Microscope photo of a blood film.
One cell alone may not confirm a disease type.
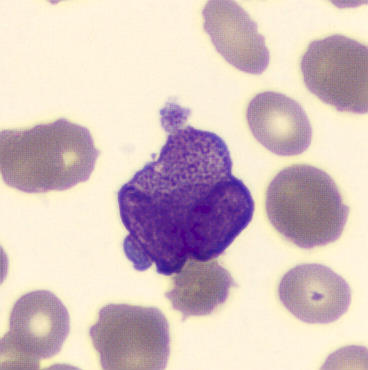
The cell is an acute promyelocytic leukemia (AML-M3) cell.